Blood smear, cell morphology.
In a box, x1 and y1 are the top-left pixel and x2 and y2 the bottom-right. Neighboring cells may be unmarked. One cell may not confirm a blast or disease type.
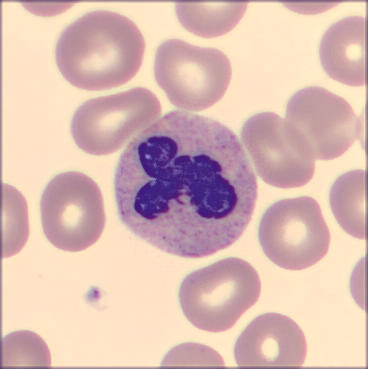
x1=112 y1=111 x2=258 y2=261: neutrophil